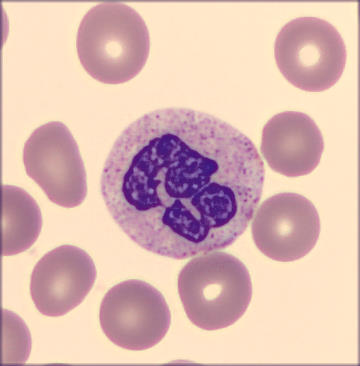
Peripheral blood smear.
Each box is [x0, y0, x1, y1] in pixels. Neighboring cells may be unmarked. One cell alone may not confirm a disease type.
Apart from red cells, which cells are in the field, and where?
Neutrophil: [100, 103, 264, 259]